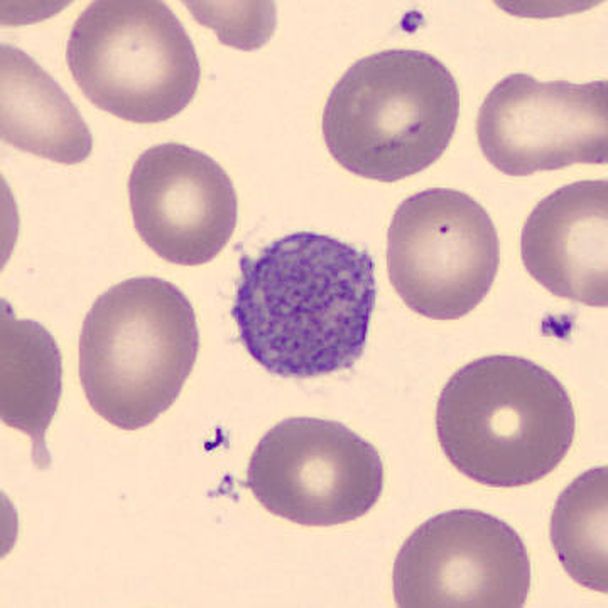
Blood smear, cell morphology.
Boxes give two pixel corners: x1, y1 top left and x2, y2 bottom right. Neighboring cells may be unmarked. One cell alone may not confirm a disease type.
Giant platelet: x1=233 y1=226 x2=379 y2=381